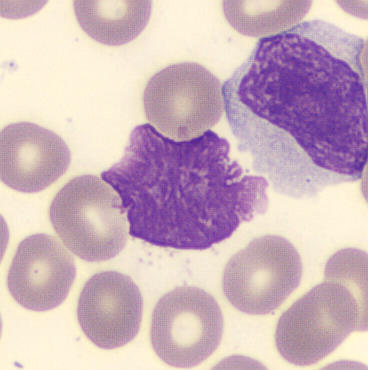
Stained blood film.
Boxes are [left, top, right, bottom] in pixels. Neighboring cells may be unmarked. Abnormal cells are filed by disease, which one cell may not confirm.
Lysed cell: [102, 121, 266, 254]
Large granular lymphocyte: [232, 19, 348, 193]